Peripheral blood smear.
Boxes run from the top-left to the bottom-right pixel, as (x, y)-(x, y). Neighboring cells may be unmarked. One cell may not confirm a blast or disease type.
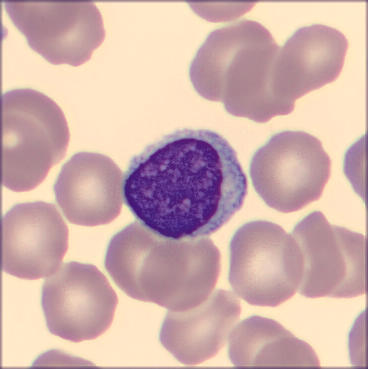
Lymphocyte: (121, 125)-(247, 240)